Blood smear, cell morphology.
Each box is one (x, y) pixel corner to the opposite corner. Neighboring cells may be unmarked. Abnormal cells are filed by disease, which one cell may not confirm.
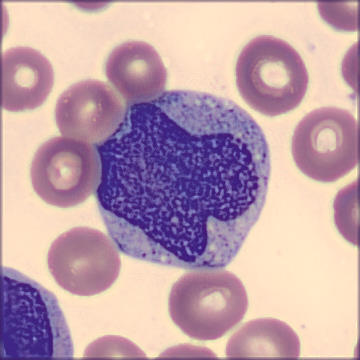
Acute promyelocytic leukemia (AML-M3) cell: (89, 85) to (274, 272)